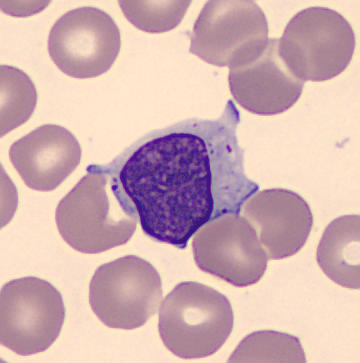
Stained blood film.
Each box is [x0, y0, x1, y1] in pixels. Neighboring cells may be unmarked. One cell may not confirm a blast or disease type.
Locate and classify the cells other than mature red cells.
Large granular lymphocyte: [110, 115, 252, 248]